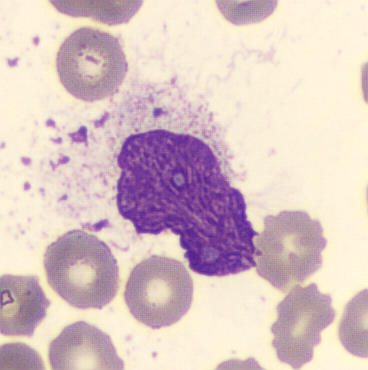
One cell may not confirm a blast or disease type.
Peripheral blood smear.
Acute promyelocytic leukemia (AML-M3) cell.